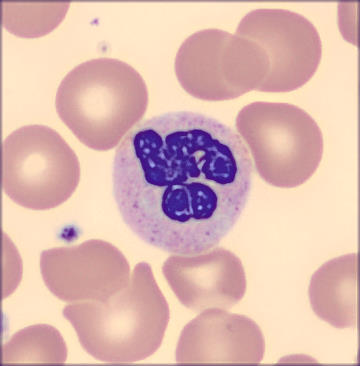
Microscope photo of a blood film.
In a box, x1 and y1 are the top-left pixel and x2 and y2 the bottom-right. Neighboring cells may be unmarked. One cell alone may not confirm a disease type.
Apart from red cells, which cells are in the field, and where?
Neutrophil: x1=110 y1=106 x2=252 y2=256